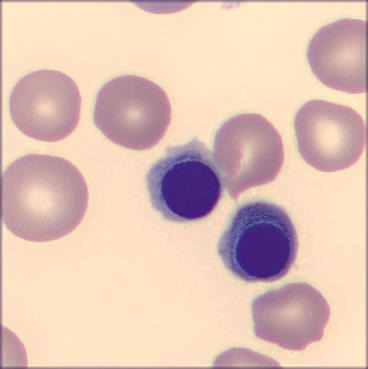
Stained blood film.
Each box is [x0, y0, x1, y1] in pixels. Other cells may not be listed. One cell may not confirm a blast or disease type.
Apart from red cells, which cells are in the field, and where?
Erythroblast: [144, 141, 221, 222]
Erythroblast: [215, 200, 299, 283]